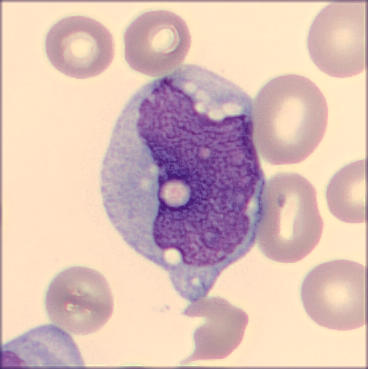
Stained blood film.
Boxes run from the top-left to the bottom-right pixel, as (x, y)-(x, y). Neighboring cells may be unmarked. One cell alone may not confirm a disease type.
(96, 61)-(267, 301): monoblast